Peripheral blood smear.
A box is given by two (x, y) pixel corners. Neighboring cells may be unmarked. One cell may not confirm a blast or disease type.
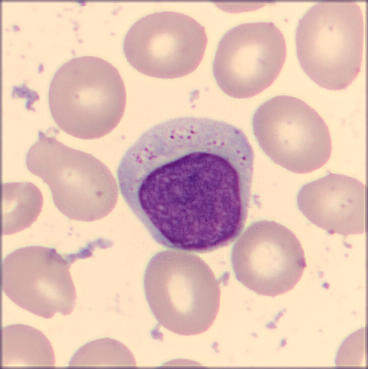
Large granular lymphocyte: (118, 115)-(257, 253)